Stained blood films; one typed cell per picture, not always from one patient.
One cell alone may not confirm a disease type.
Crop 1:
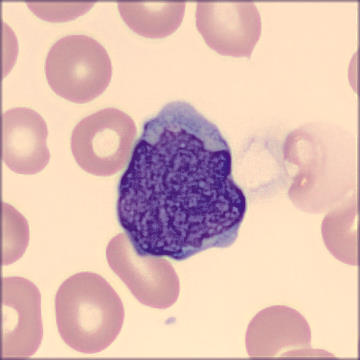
Undifferentiated blast.
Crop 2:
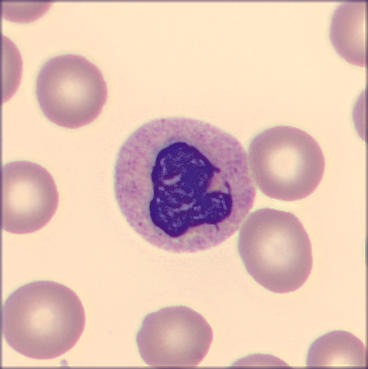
Neutrophil.
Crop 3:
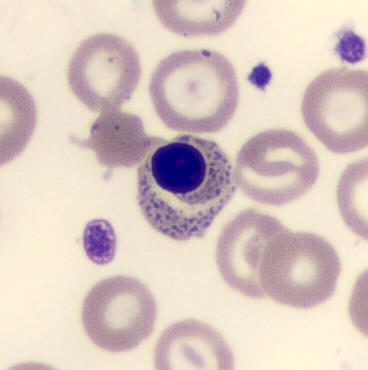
Erythroblast.
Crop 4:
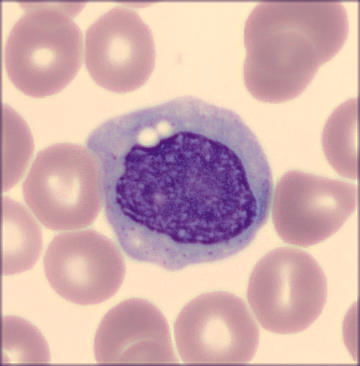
Monocyte.